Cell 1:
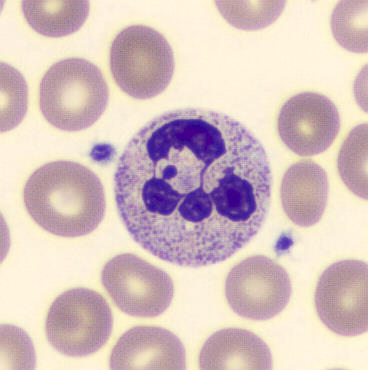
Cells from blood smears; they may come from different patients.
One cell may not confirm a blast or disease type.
Neutrophil.
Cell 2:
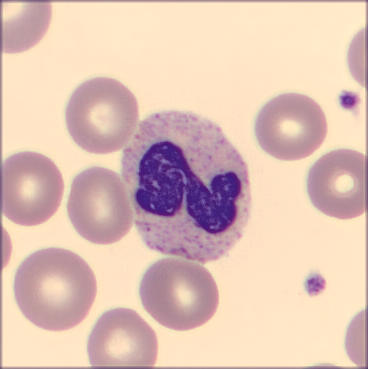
Neutrophil.
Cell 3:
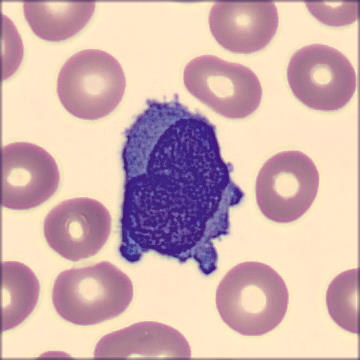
Acute promyelocytic leukemia (AML-M3) cell.
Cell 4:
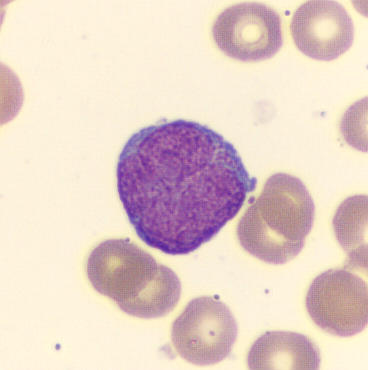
Acute promyelocytic leukemia (AML-M3) cell.